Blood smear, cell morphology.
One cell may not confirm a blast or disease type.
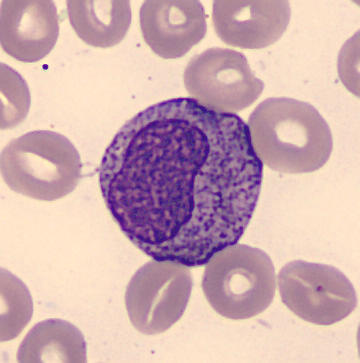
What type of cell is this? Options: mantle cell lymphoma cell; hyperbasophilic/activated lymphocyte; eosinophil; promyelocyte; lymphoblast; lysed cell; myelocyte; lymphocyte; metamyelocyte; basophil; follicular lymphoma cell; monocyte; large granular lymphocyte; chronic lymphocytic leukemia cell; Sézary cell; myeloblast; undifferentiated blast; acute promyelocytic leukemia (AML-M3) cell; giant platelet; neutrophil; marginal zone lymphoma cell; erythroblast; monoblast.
Promyelocyte.